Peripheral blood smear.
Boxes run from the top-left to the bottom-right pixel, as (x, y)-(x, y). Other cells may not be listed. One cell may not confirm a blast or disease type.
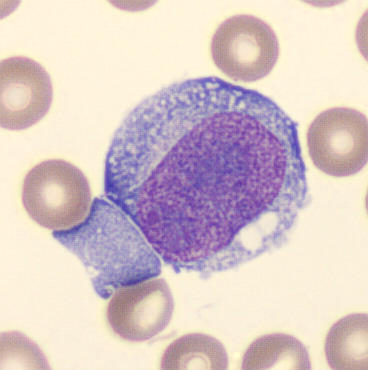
Monoblast: (102, 70)-(308, 279)